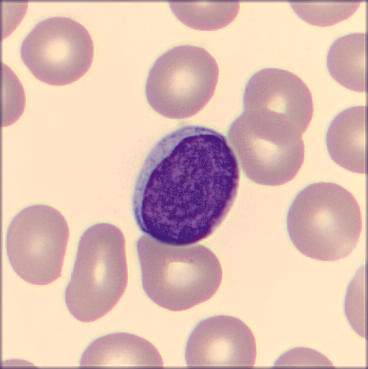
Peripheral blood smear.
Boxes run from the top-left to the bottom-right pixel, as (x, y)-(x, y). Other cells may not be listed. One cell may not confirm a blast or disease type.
Chronic lymphocytic leukemia cell: (131, 122)-(240, 246)